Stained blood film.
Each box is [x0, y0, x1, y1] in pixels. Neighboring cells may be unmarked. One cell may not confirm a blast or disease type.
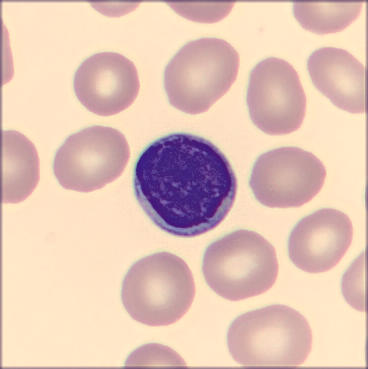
[131, 129, 237, 239]: chronic lymphocytic leukemia cell